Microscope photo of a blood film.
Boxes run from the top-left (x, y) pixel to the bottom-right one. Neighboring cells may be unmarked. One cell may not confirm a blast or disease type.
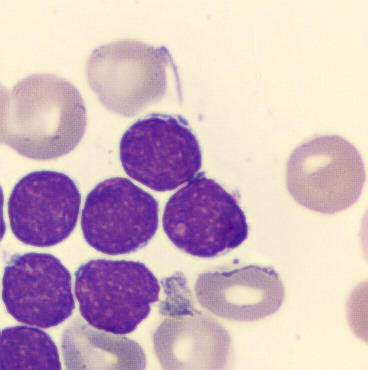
4 cells are marked: follicular lymphoma cell (4).
Follicular lymphoma cell: (7, 145) to (77, 244)
Follicular lymphoma cell: (70, 252) to (162, 337)
Follicular lymphoma cell: (116, 111) to (205, 191)
Follicular lymphoma cell: (166, 162) to (268, 259)